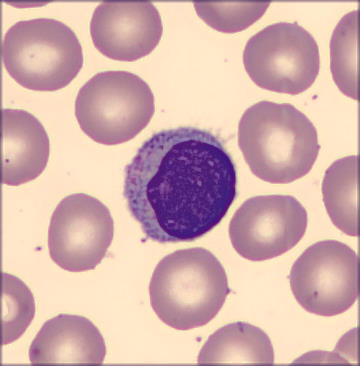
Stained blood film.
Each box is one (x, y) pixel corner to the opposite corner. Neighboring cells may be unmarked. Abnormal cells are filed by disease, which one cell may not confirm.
Large granular lymphocyte: (123, 124) to (237, 244)